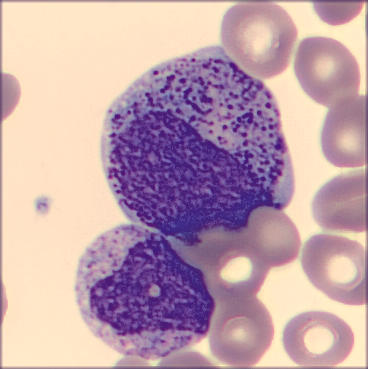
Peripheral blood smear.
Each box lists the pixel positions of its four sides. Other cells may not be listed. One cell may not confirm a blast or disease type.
left=71, top=233, right=213, bottom=369: myelocyte
left=100, top=48, right=291, bottom=246: promyelocyte